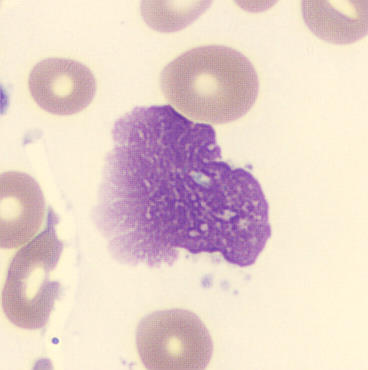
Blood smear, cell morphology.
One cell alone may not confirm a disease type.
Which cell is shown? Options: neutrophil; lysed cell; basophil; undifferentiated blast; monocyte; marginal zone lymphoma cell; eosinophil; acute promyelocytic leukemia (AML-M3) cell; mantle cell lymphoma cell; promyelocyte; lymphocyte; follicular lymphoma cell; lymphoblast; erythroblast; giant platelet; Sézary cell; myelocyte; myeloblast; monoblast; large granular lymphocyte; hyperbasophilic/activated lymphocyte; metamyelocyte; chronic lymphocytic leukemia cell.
The cell is a lysed cell.